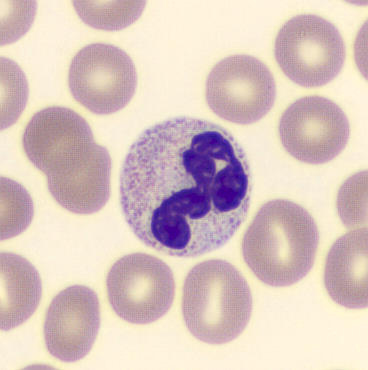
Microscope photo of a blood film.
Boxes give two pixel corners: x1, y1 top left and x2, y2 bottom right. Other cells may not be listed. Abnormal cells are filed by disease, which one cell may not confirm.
Neutrophil: x1=116 y1=114 x2=255 y2=261